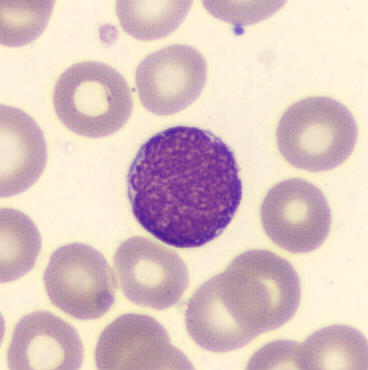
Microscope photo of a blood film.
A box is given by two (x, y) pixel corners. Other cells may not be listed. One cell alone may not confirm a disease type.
(125, 123)-(245, 250): mantle cell lymphoma cell